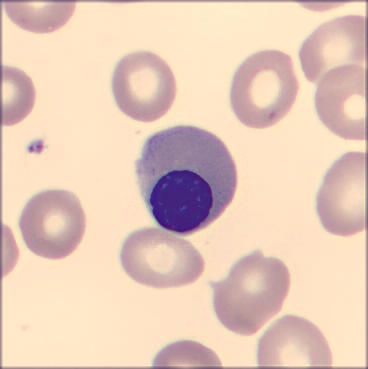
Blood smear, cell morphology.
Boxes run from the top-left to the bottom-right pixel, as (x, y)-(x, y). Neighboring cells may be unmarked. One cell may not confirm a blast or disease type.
Erythroblast: (135, 123)-(237, 235)